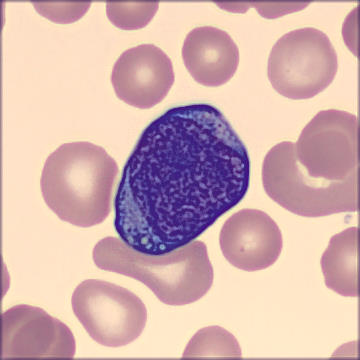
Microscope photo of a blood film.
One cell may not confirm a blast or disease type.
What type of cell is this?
Lymphoblast.